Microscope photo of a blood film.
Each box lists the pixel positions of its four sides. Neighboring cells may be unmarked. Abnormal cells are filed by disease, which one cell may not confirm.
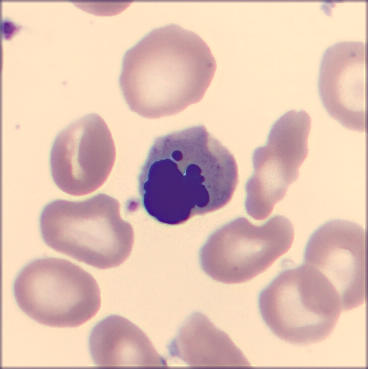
Erythroblast: left=136, top=123, right=238, bottom=223